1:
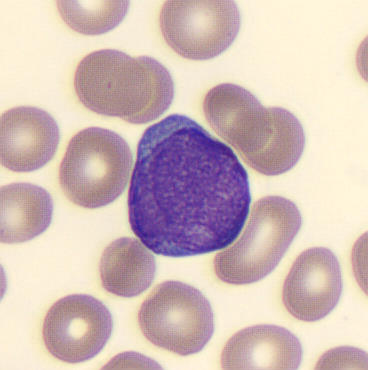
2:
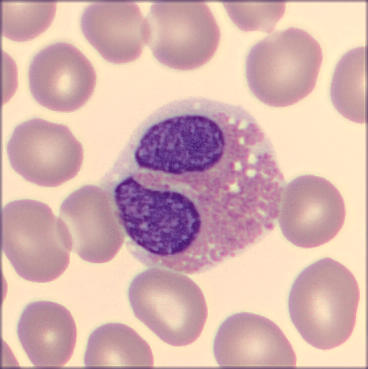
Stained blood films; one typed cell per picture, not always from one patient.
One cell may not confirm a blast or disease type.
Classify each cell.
1: myeloblast
2: eosinophil